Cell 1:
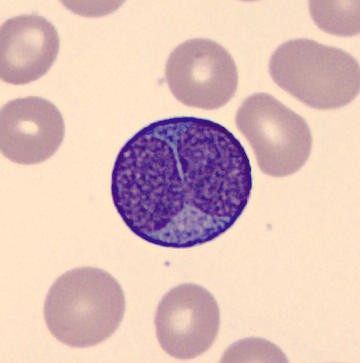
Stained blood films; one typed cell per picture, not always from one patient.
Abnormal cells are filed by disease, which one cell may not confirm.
Myeloblast.
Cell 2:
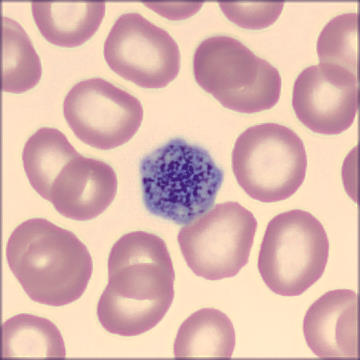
Giant platelet.